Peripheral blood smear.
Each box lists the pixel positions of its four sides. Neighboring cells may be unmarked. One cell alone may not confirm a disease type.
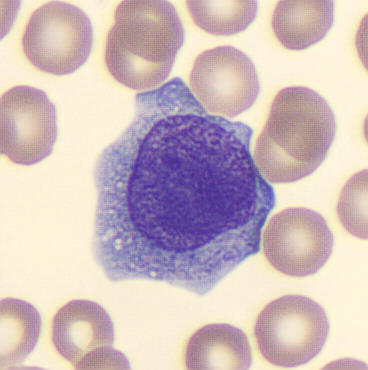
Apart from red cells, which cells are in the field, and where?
Monoblast: left=90, top=68, right=276, bottom=297